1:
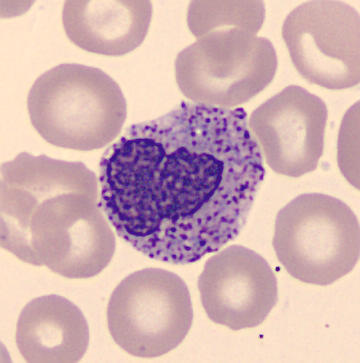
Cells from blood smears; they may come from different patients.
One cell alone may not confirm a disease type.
Metamyelocyte.
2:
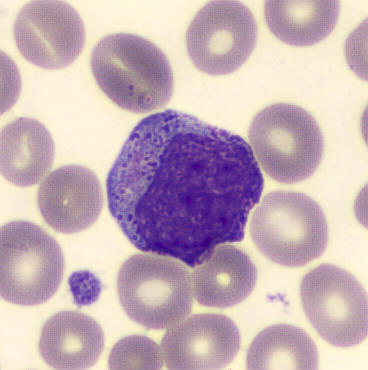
Promyelocyte.
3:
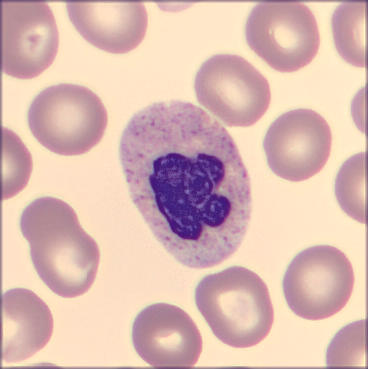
Neutrophil.